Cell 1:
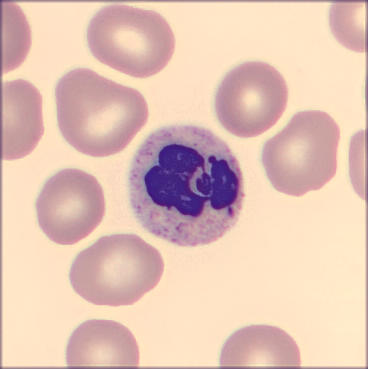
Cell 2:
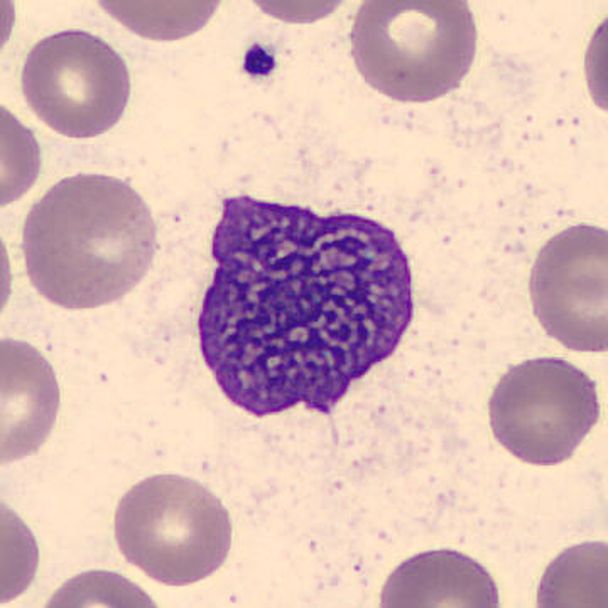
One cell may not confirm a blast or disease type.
Stained blood films; one typed cell per picture, not always from one patient.
Cell 1: neutrophil
Cell 2: lysed cell